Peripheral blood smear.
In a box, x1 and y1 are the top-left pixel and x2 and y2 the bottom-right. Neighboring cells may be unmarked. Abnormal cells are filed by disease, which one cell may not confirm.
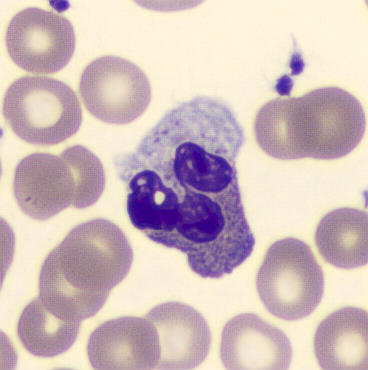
x1=119 y1=97 x2=259 y2=279: neutrophil